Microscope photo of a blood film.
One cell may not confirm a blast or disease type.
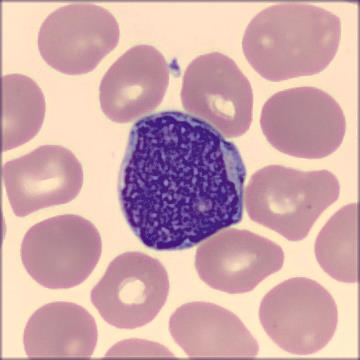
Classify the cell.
Undifferentiated blast.